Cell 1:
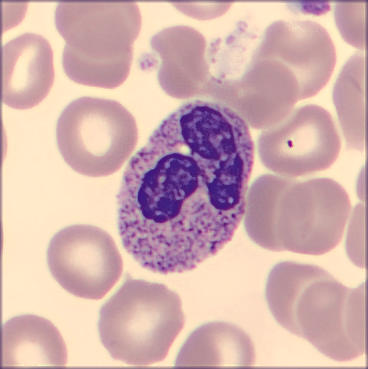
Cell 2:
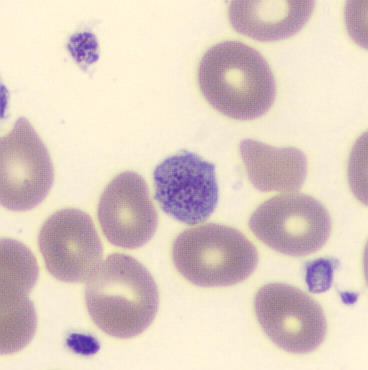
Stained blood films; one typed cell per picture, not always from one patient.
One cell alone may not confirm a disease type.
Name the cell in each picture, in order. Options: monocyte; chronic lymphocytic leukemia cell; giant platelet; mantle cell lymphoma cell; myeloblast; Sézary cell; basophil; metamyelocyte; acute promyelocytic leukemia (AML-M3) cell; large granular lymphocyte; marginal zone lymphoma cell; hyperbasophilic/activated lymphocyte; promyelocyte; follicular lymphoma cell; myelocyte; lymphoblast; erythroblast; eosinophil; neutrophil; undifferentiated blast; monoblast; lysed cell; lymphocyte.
Cell 1: neutrophil
Cell 2: giant platelet